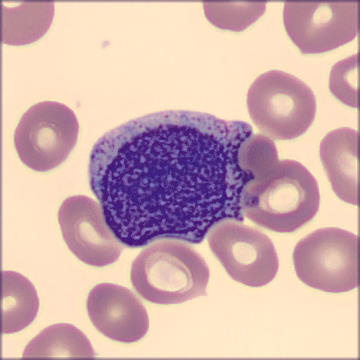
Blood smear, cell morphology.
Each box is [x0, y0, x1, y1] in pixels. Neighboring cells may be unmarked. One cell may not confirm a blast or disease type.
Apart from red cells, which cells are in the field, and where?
Acute promyelocytic leukemia (AML-M3) cell: [87, 105, 267, 249]